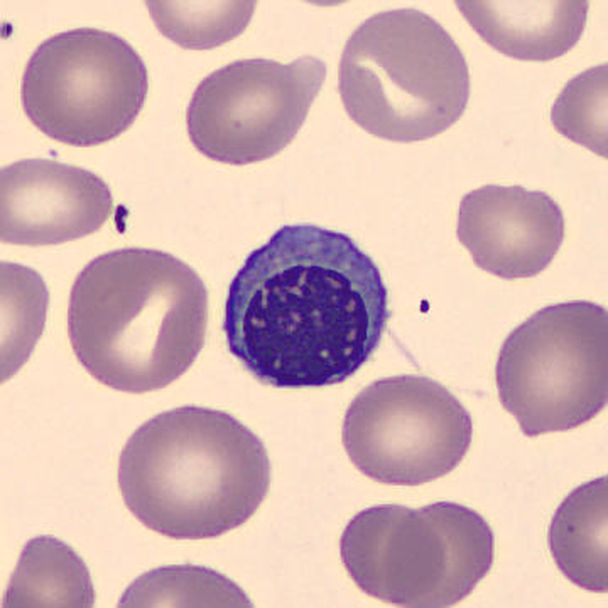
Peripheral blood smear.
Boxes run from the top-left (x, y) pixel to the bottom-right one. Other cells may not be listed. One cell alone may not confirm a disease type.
Erythroblast: (221, 221) to (393, 392)